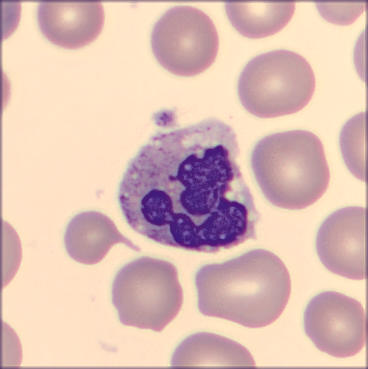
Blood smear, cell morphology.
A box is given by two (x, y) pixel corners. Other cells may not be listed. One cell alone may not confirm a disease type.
Neutrophil: (116, 118)-(259, 256)